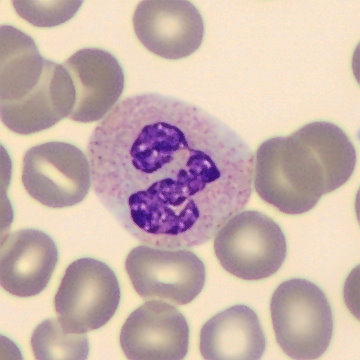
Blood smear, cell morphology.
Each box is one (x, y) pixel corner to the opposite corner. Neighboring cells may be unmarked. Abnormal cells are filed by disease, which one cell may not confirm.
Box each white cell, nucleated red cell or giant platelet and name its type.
Neutrophil: (85, 91) to (256, 251)